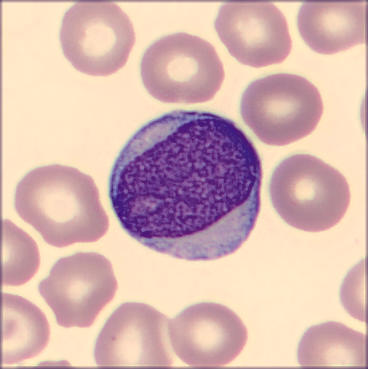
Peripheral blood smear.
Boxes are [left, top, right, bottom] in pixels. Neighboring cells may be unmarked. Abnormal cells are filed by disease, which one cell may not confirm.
[107, 106, 263, 260]: myeloblast